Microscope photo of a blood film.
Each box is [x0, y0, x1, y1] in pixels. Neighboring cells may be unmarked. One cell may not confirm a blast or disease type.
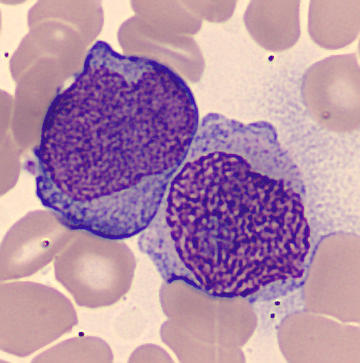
[32, 43, 198, 238]: monoblast